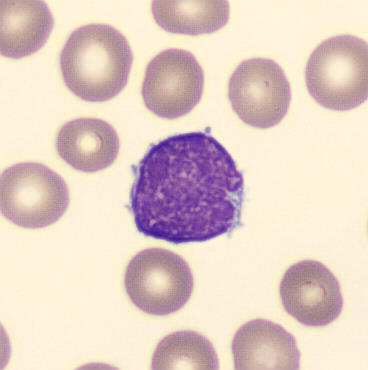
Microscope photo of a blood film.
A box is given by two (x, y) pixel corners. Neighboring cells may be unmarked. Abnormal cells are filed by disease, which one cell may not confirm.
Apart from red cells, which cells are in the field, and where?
Lymphoblast: (127, 128)-(247, 247)